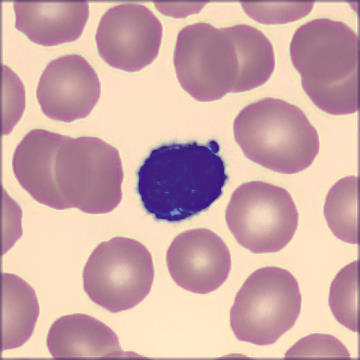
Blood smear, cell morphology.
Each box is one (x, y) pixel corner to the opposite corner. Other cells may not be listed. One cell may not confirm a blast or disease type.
(135, 136) to (227, 223): chronic lymphocytic leukemia cell